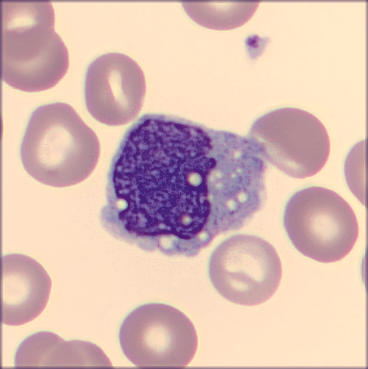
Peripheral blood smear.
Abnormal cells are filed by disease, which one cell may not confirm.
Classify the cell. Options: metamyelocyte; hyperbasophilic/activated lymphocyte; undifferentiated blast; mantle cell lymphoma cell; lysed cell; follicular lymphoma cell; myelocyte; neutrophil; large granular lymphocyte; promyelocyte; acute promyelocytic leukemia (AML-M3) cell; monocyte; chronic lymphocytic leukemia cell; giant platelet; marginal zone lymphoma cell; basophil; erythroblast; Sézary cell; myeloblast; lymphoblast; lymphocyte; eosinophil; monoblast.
The cell is a monocyte.